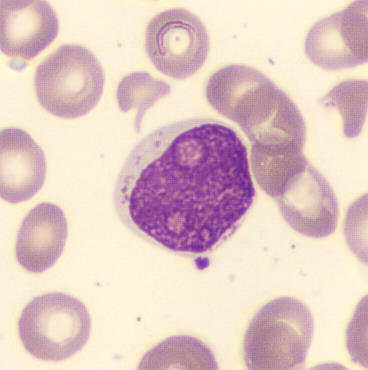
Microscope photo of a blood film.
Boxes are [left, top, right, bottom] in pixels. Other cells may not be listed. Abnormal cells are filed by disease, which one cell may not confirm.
Lymphoblast: [114, 117, 258, 258]